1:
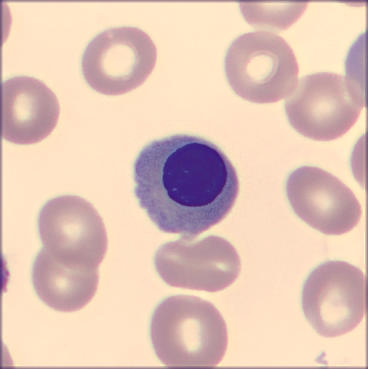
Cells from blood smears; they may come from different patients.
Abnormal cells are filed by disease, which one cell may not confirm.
Erythroblast.
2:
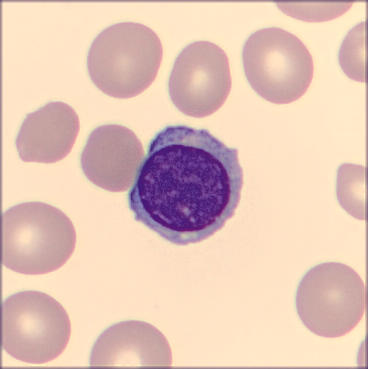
Chronic lymphocytic leukemia cell.